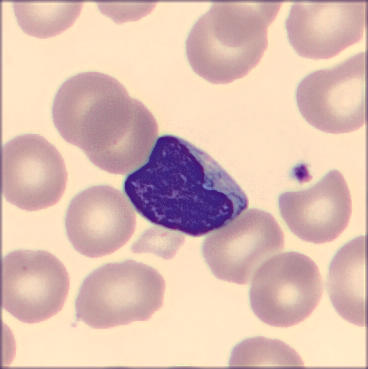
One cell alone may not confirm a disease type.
Stained blood film.
This is a chronic lymphocytic leukemia cell.